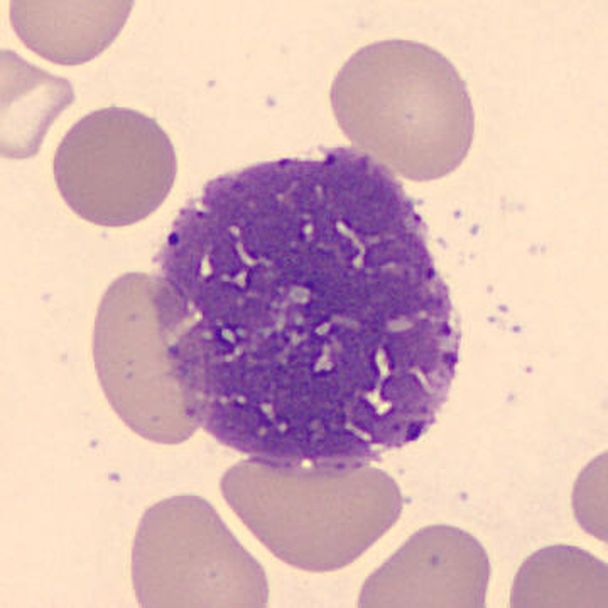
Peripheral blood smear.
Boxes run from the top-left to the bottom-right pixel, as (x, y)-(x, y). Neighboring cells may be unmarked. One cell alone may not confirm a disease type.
(154, 137)-(466, 478): lysed cell